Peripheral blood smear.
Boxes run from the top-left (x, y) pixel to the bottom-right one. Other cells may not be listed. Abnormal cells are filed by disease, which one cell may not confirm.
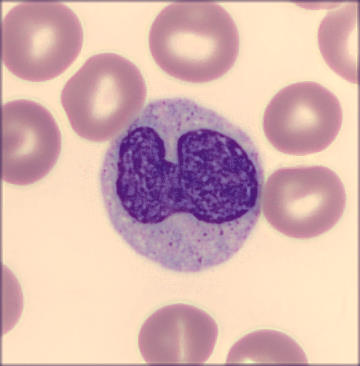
Monocyte: (97, 96) to (266, 275)